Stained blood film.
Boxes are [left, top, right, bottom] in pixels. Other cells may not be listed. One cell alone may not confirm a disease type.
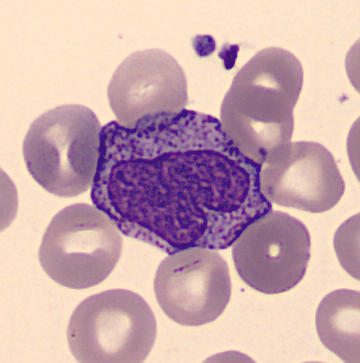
Metamyelocyte: [89, 104, 265, 257]